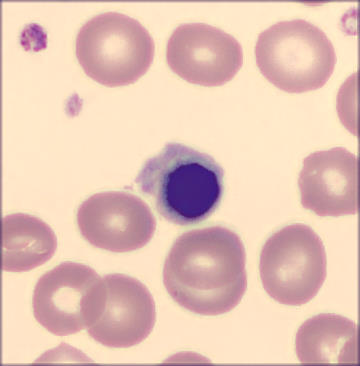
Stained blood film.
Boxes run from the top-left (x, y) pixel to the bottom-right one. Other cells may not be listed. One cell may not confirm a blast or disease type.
(135, 142) to (227, 223): erythroblast